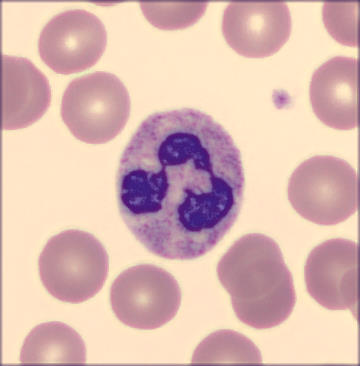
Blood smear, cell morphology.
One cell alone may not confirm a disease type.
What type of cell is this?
Neutrophil.